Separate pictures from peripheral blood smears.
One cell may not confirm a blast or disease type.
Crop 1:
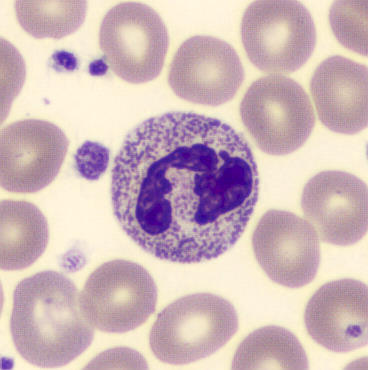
Neutrophil.
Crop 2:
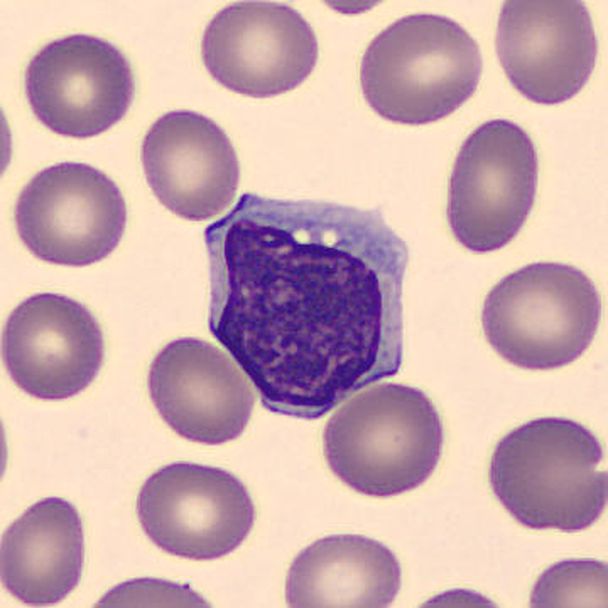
Marginal zone lymphoma cell.
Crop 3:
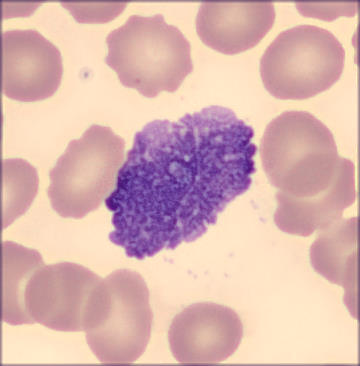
Lysed cell.
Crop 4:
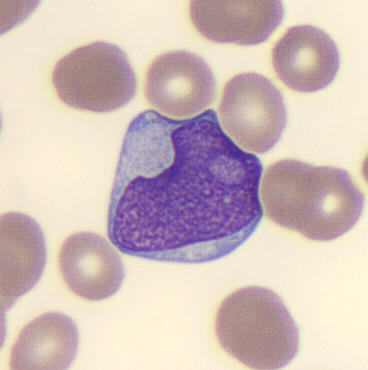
Undifferentiated blast.
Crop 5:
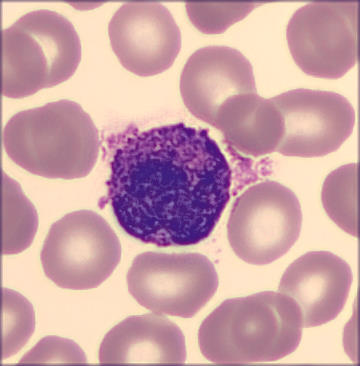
Basophil.
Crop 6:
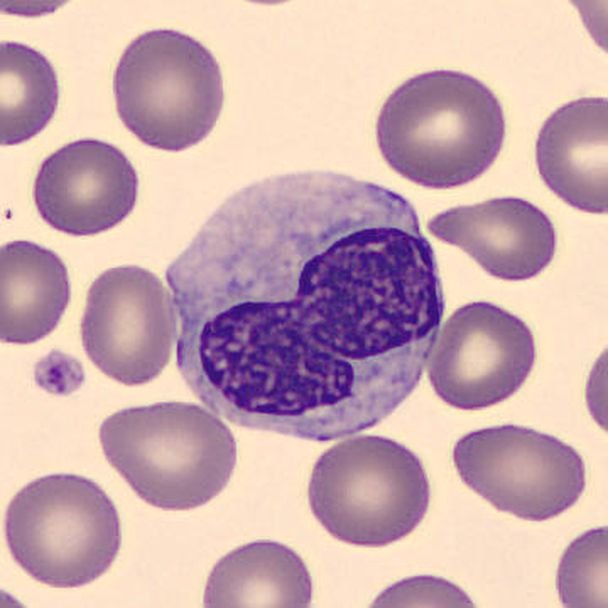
Monocyte.